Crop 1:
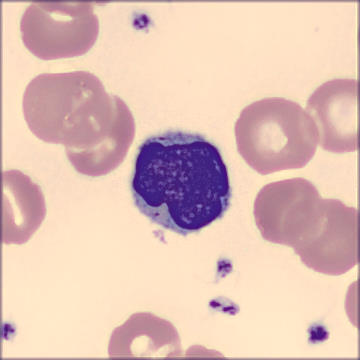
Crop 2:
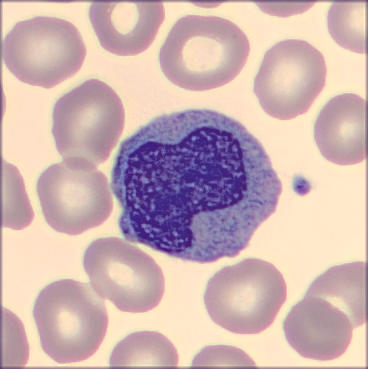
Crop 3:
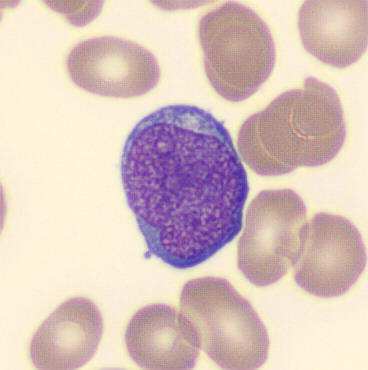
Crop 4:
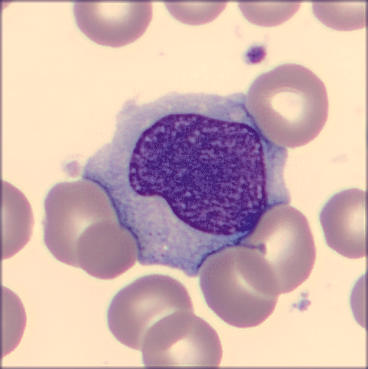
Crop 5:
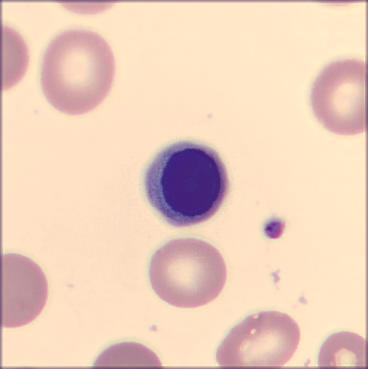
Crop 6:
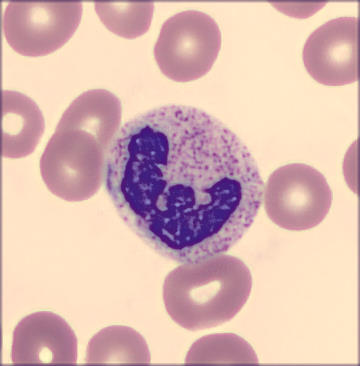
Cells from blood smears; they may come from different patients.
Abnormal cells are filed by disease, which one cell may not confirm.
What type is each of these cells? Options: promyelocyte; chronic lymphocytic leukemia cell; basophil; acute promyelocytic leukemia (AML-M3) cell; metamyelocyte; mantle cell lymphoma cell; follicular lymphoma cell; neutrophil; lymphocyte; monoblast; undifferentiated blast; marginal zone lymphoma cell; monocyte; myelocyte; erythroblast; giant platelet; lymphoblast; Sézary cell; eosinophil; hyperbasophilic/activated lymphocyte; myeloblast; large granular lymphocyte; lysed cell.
Crop 1: large granular lymphocyte
Crop 2: monocyte
Crop 3: myeloblast
Crop 4: hyperbasophilic/activated lymphocyte
Crop 5: erythroblast
Crop 6: neutrophil